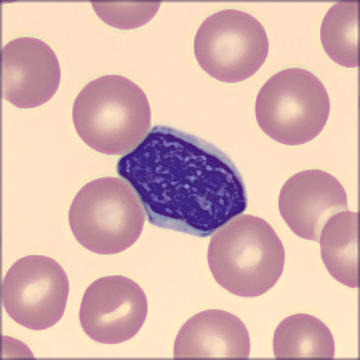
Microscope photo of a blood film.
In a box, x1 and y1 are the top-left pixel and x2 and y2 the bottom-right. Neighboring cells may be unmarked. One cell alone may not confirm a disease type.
Chronic lymphocytic leukemia cell: x1=118 y1=122 x2=248 y2=239